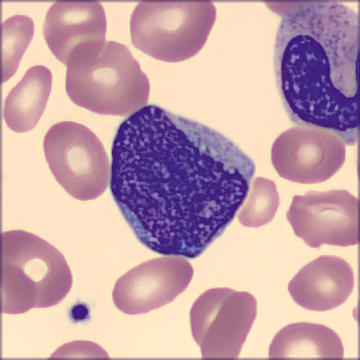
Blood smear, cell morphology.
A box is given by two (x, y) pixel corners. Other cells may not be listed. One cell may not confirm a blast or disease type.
(108, 104)-(254, 259): undifferentiated blast
(269, 7)-(352, 135): neutrophil